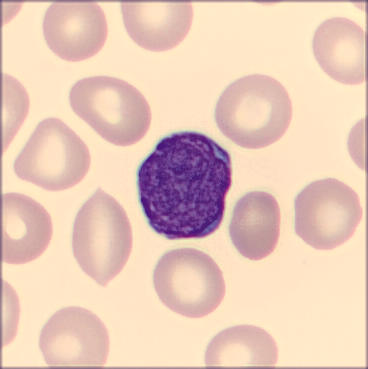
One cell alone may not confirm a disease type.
Microscope photo of a blood film.
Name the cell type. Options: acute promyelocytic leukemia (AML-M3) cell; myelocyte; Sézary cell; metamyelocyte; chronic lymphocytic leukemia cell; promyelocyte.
This is a Sézary cell.